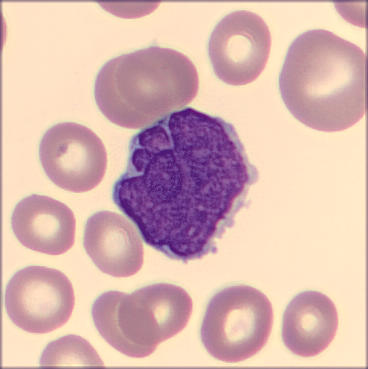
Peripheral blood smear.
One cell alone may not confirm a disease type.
The cell is a lymphoblast.